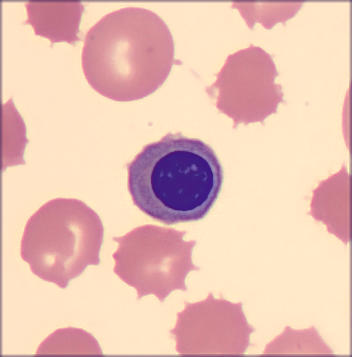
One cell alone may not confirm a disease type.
Peripheral blood smear.
The cell is an erythroblast.